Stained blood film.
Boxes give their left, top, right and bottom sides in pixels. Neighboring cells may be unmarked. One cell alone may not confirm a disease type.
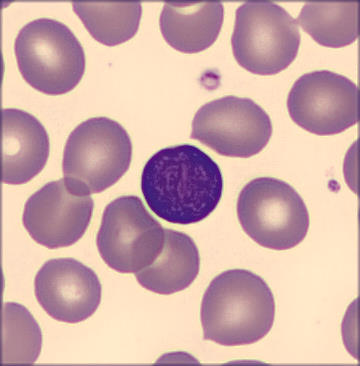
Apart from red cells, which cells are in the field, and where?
Follicular lymphoma cell: left=139, top=143, right=222, bottom=224